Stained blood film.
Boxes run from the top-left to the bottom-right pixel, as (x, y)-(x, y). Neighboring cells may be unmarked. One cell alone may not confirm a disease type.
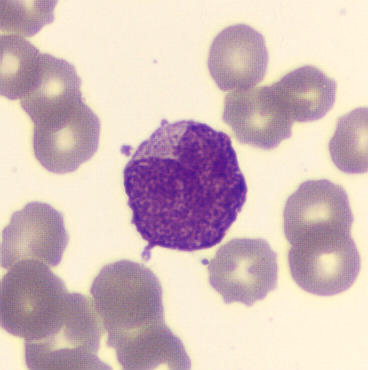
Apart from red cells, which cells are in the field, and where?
Acute promyelocytic leukemia (AML-M3) cell: (121, 117)-(250, 254)